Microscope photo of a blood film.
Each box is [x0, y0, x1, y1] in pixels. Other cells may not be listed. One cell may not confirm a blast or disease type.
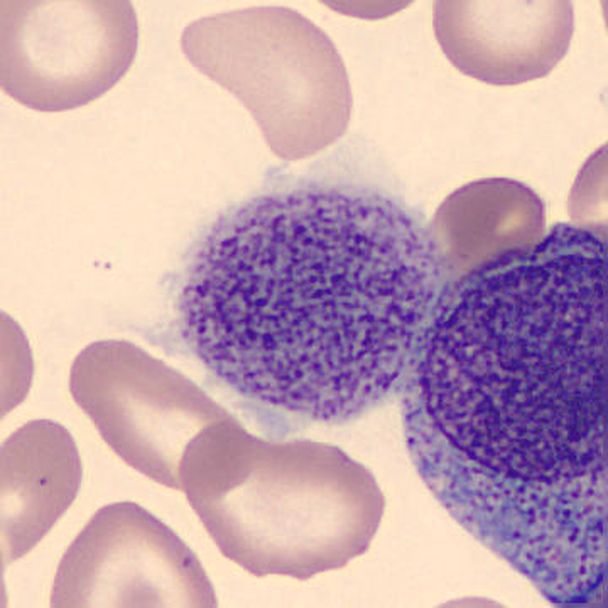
Giant platelet: [173, 151, 445, 428]